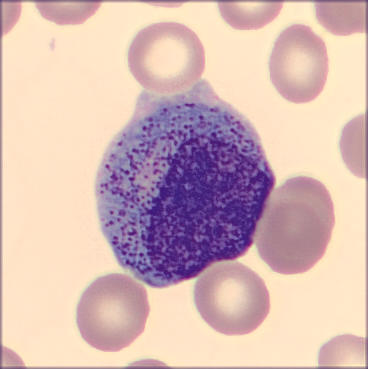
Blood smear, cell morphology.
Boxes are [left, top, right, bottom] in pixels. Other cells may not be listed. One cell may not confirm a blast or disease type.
Promyelocyte: [93, 78, 275, 288]